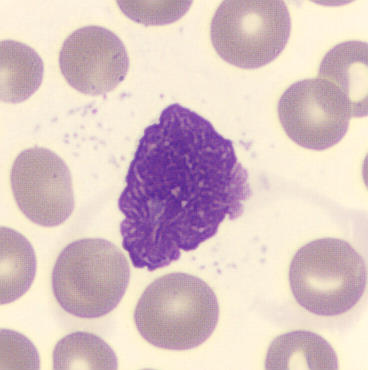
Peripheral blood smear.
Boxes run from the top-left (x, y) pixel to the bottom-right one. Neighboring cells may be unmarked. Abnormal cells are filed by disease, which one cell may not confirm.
Lysed cell: (113, 103) to (250, 272)